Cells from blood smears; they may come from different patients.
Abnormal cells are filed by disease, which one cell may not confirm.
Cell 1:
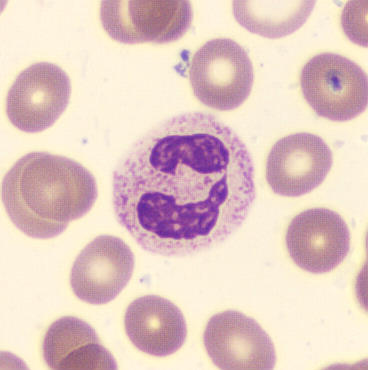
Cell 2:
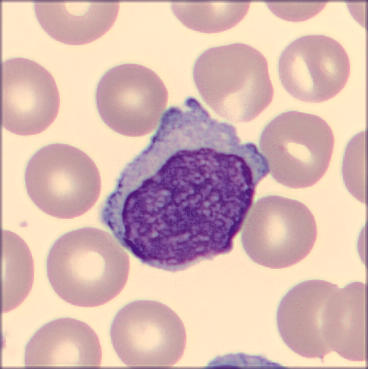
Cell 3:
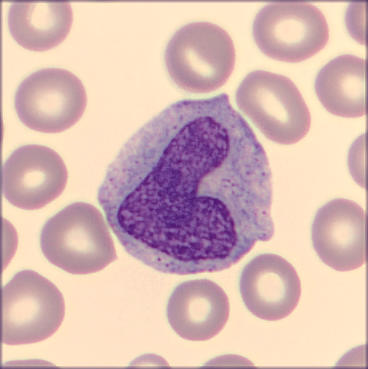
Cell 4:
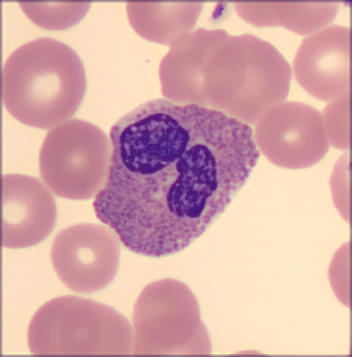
Cell 1: neutrophil
Cell 2: chronic lymphocytic leukemia cell
Cell 3: monocyte
Cell 4: eosinophil